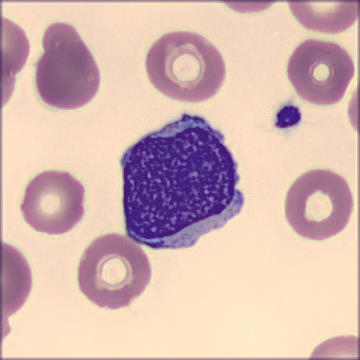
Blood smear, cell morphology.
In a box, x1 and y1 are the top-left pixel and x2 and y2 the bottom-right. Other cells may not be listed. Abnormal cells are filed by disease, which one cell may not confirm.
Undifferentiated blast: x1=118 y1=113 x2=244 y2=252